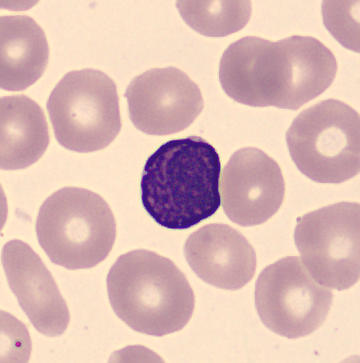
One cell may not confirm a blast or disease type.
Peripheral blood smear.
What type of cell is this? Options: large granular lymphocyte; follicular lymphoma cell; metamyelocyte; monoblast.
This is a follicular lymphoma cell.